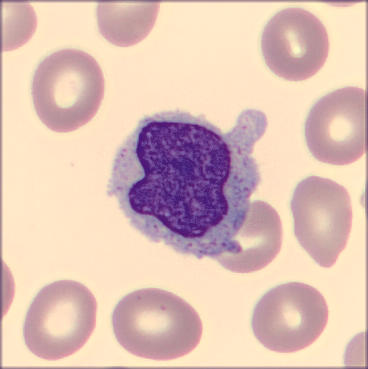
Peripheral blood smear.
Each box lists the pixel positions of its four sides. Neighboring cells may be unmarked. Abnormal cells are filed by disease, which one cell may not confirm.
left=106, top=106, right=257, bottom=259: large granular lymphocyte